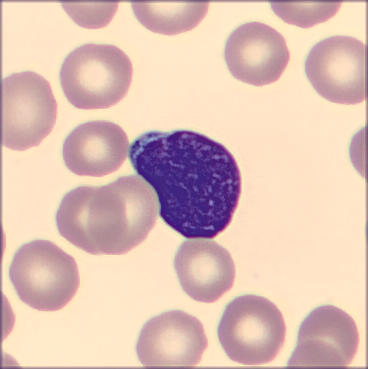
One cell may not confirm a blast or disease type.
Stained blood film.
The cell is a lymphoblast.